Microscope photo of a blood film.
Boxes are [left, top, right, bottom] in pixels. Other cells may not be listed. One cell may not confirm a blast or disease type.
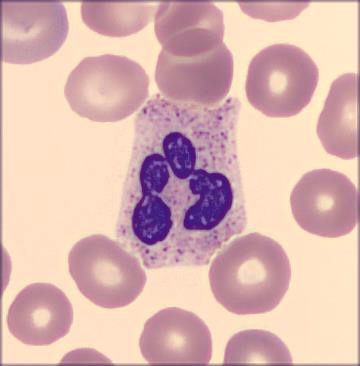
Neutrophil: [115, 91, 246, 270]